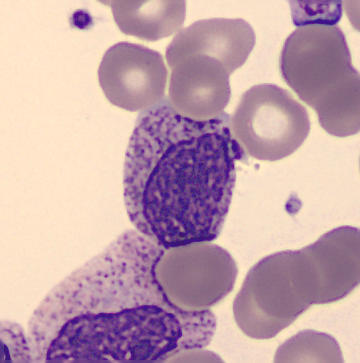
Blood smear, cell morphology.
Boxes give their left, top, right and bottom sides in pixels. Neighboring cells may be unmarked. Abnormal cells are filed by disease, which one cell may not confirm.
left=121, top=100, right=239, bottom=249: myelocyte